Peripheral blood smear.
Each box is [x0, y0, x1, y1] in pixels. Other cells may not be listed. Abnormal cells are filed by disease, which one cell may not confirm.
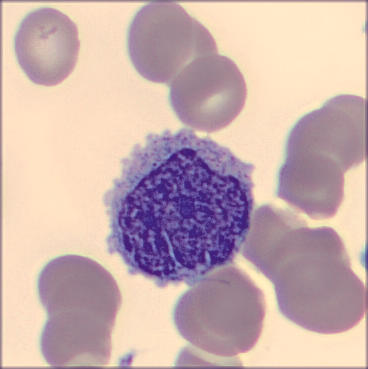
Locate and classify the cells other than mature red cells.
Monocyte: [101, 127, 256, 286]